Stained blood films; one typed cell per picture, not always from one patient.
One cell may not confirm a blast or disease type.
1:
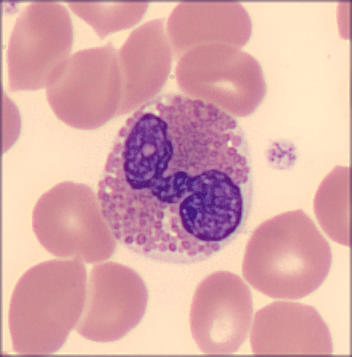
Eosinophil.
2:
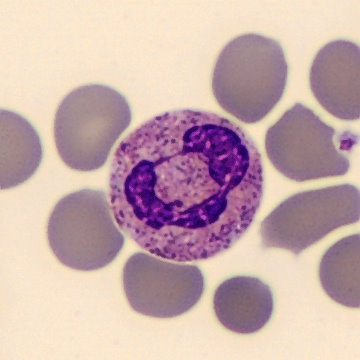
Neutrophil.
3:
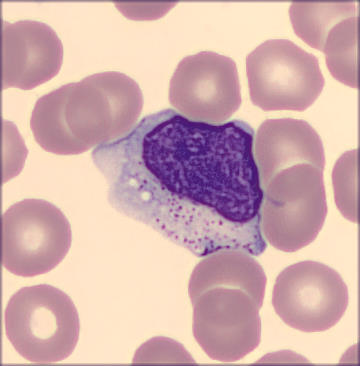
Large granular lymphocyte.